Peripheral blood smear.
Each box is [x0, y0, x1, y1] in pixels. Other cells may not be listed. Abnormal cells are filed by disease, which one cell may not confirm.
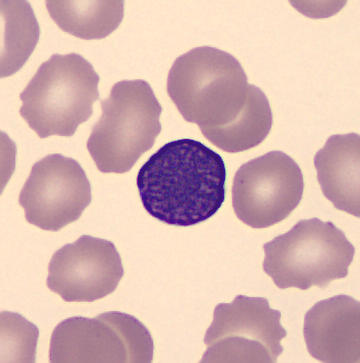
[135, 136, 227, 228]: follicular lymphoma cell